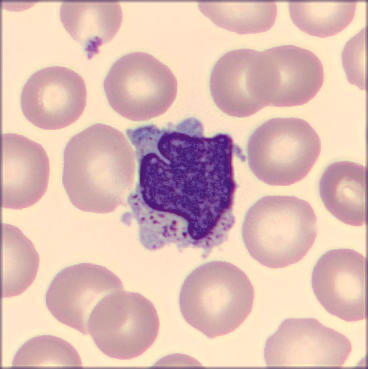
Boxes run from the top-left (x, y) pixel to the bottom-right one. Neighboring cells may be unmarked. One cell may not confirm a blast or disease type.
Microscope photo of a blood film.
(124, 115) to (238, 254): large granular lymphocyte